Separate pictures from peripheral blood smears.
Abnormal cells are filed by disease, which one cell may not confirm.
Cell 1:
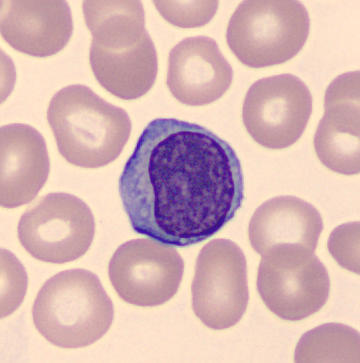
Hyperbasophilic/activated lymphocyte.
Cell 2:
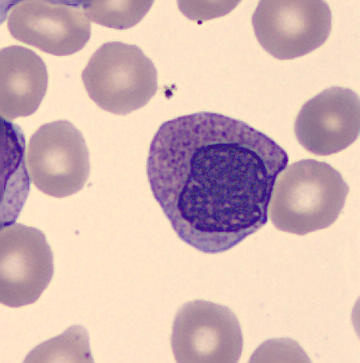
Acute promyelocytic leukemia (AML-M3) cell.
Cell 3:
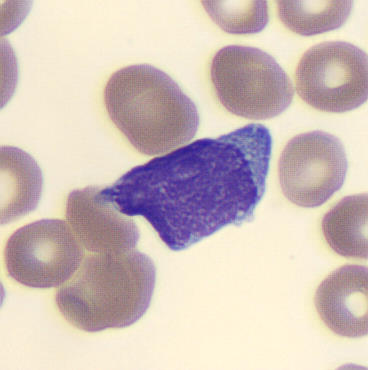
Undifferentiated blast.
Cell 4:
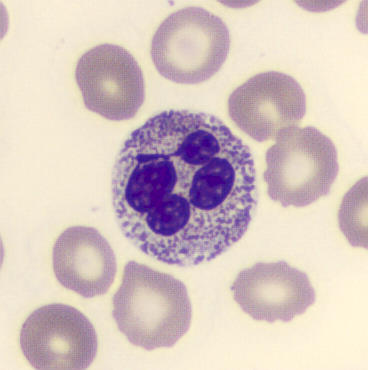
Neutrophil.
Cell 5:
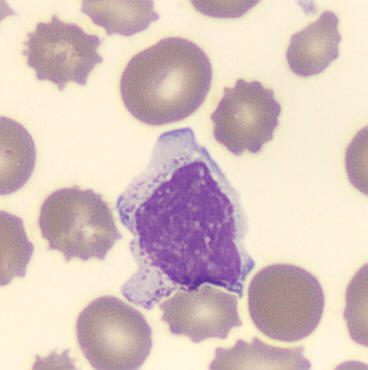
Large granular lymphocyte.
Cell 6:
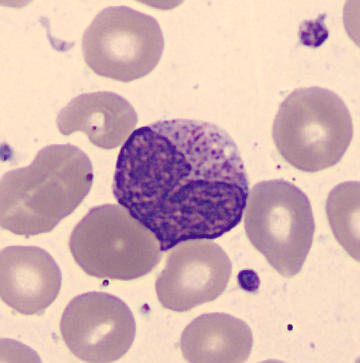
Metamyelocyte.
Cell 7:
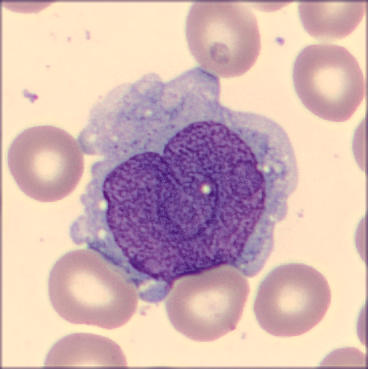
Monoblast.
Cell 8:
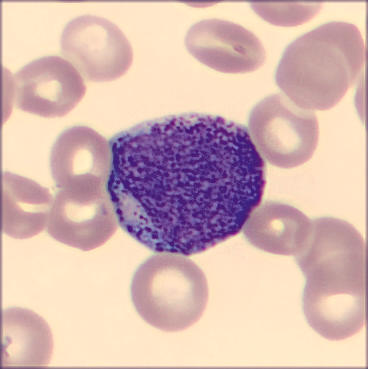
Myelocyte.